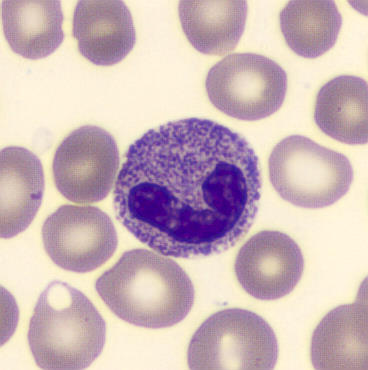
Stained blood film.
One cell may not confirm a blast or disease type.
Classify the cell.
The cell is a neutrophil.